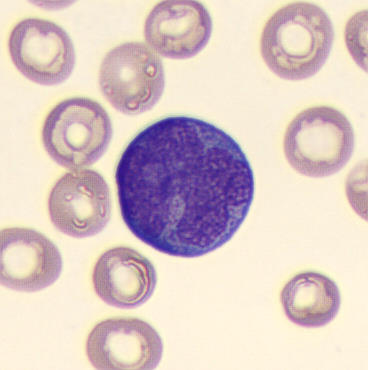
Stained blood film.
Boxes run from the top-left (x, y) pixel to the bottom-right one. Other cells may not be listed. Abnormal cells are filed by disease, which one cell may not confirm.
Acute promyelocytic leukemia (AML-M3) cell: (112, 107) to (258, 259)